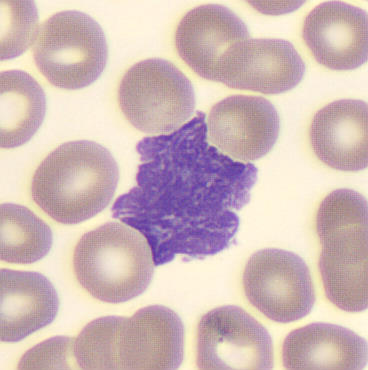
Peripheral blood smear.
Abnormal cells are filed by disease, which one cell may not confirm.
Classified as a lysed cell.